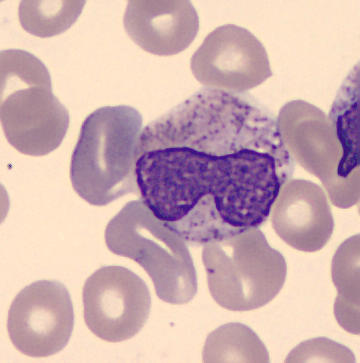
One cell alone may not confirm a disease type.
Peripheral blood smear.
Metamyelocyte.